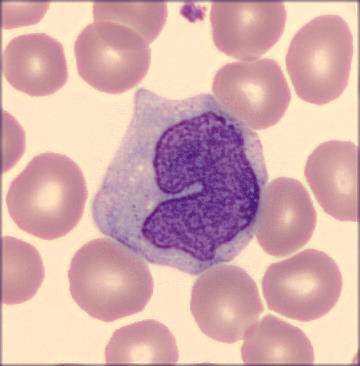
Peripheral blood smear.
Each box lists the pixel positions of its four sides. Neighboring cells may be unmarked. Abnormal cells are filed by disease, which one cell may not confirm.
left=90, top=87, right=266, bottom=277: monocyte